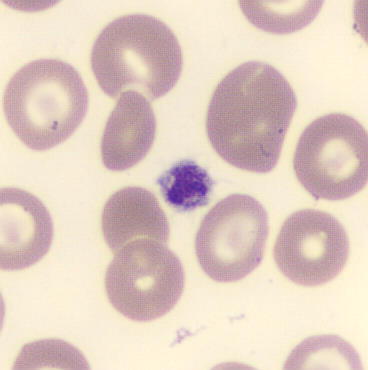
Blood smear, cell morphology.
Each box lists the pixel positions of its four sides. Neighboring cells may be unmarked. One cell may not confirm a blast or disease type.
left=139, top=149, right=221, bottom=216: giant platelet